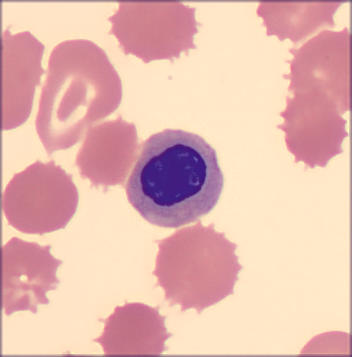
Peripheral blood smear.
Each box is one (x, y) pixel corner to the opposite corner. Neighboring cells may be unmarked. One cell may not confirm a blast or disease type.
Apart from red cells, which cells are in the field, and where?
Erythroblast: (126, 128) to (224, 229)